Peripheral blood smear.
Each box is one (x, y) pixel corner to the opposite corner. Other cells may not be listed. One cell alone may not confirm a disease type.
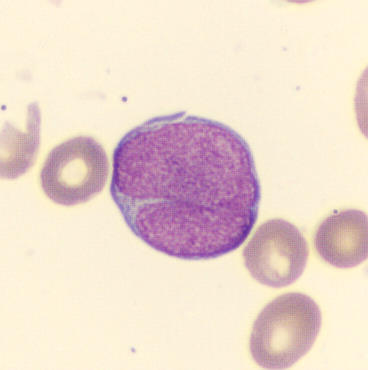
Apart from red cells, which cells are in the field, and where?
Acute promyelocytic leukemia (AML-M3) cell: (108, 111) to (263, 263)